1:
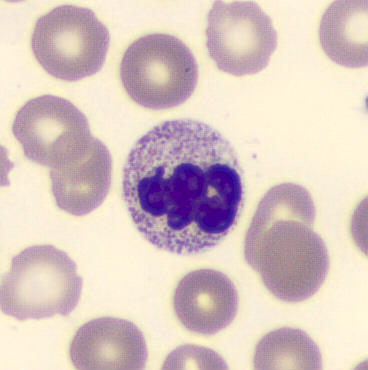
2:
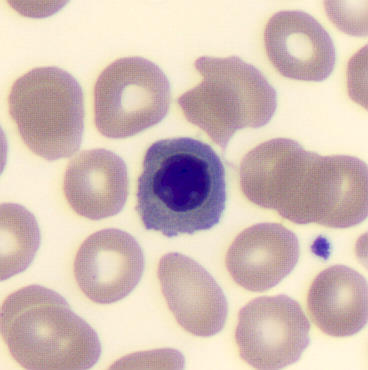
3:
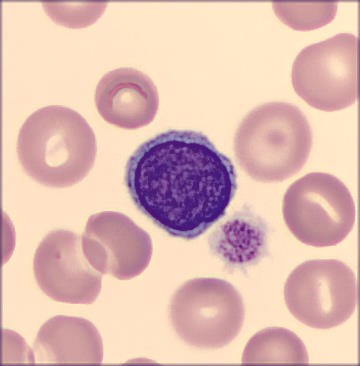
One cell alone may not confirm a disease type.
Separate pictures from peripheral blood smears.
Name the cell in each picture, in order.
1: neutrophil
2: erythroblast
3: lymphocyte